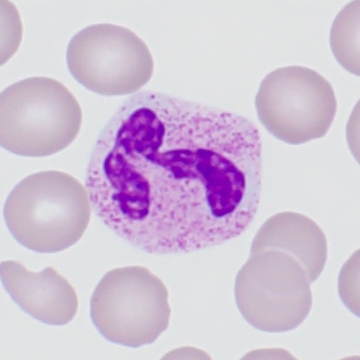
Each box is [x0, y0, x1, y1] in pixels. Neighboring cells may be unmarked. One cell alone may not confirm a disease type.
Blood smear, cell morphology.
[83, 85, 266, 256]: neutrophil